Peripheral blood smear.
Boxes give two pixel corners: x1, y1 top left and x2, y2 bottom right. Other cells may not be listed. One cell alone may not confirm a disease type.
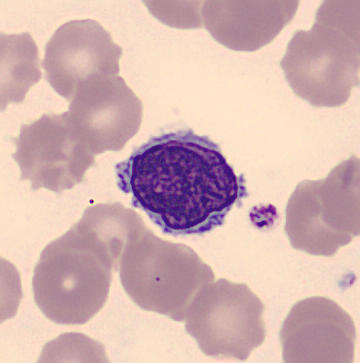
Sézary cell: x1=124 y1=125 x2=240 y2=237